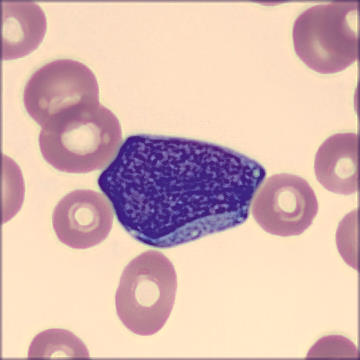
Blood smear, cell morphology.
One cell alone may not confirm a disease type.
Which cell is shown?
Undifferentiated blast.